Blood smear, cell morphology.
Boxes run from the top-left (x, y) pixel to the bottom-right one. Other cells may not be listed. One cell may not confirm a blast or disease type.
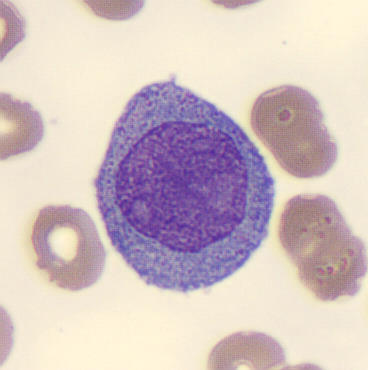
Monoblast: (91, 77) to (273, 298)
Monoblast: (181, 0) to (291, 9)